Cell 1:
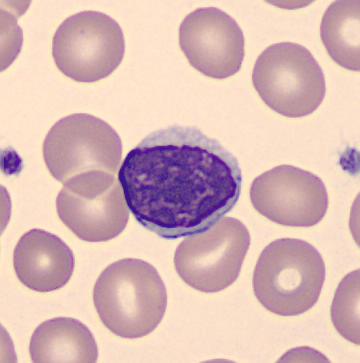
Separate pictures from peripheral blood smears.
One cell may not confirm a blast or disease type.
Chronic lymphocytic leukemia cell.
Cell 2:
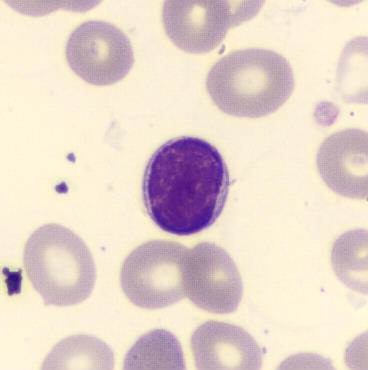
Lymphocyte.
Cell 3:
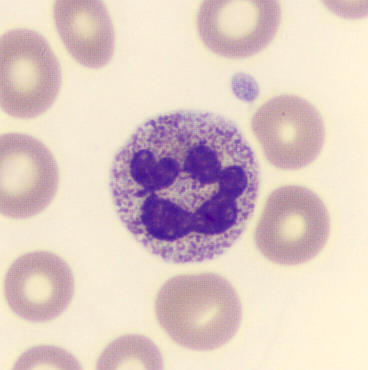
Neutrophil.
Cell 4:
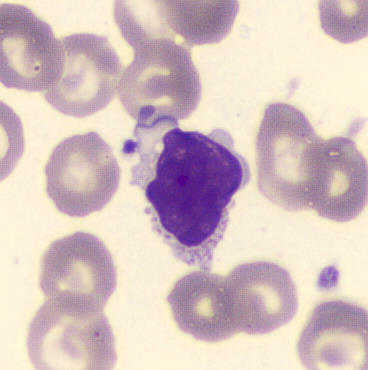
Large granular lymphocyte.
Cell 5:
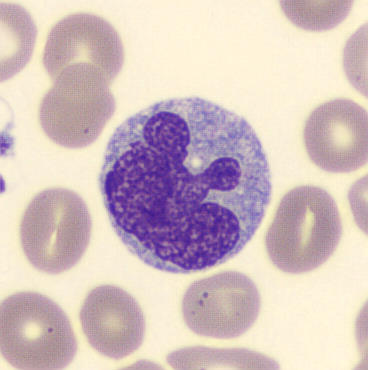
Monocyte.
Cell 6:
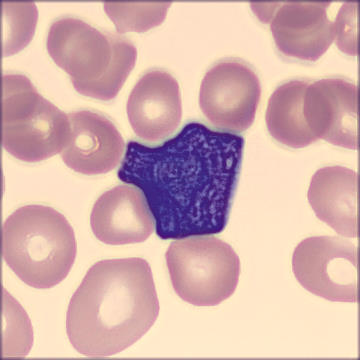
Lymphoblast.